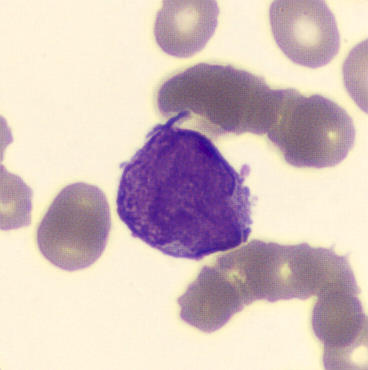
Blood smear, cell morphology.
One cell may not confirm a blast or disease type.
This is an acute promyelocytic leukemia (AML-M3) cell.